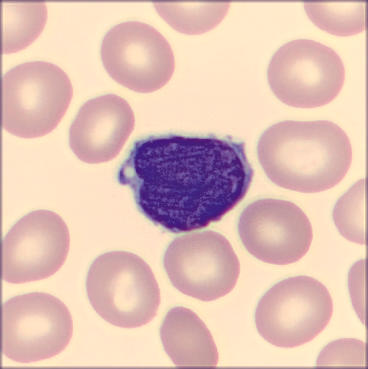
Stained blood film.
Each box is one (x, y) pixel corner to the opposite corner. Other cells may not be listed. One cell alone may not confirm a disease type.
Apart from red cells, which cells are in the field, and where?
Sézary cell: (119, 129) to (251, 233)